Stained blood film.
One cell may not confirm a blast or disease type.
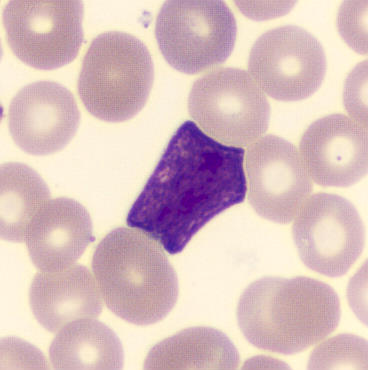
Follicular lymphoma cell.